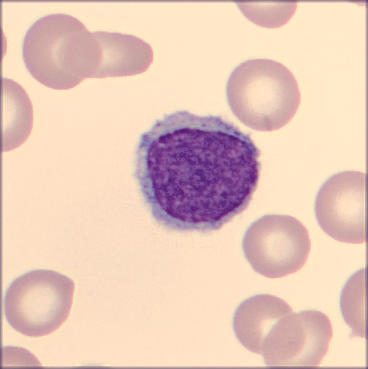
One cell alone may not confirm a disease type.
Blood smear, cell morphology.
Marginal zone lymphoma cell.